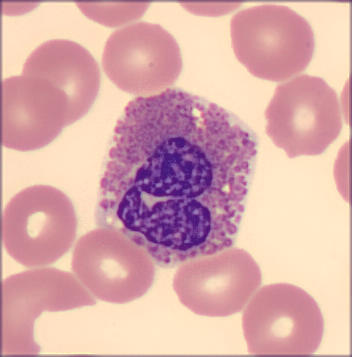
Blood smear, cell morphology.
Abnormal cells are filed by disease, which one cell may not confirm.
Classified as an eosinophil.